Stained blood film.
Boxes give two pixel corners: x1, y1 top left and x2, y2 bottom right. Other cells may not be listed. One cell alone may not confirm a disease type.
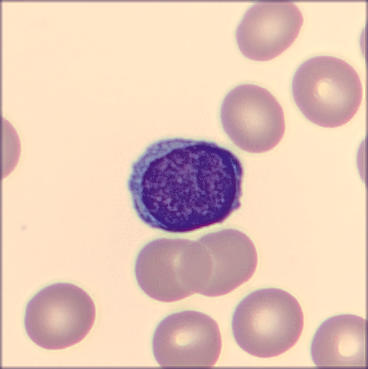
Follicular lymphoma cell: x1=126 y1=134 x2=244 y2=234